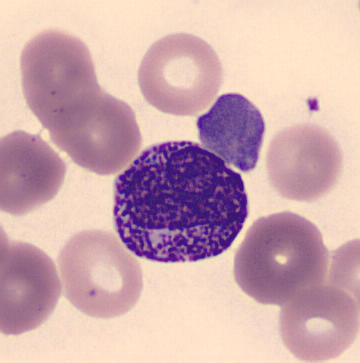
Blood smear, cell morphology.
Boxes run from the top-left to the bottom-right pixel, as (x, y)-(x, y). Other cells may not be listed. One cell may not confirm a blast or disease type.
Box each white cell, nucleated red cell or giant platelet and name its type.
Metamyelocyte: (111, 137)-(249, 265)